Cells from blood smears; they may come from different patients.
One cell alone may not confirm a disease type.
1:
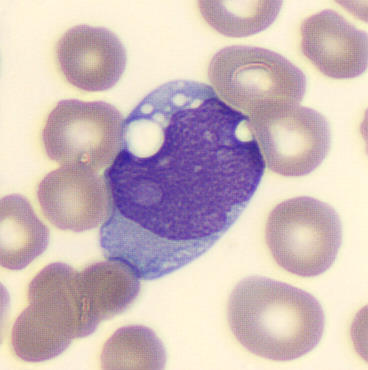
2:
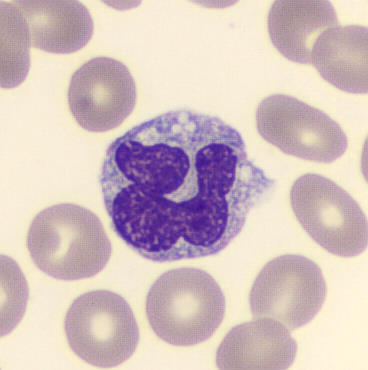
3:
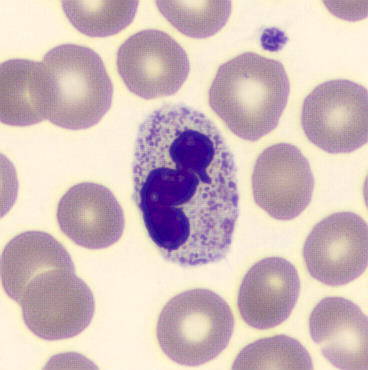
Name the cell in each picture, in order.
1: myeloblast
2: monocyte
3: neutrophil